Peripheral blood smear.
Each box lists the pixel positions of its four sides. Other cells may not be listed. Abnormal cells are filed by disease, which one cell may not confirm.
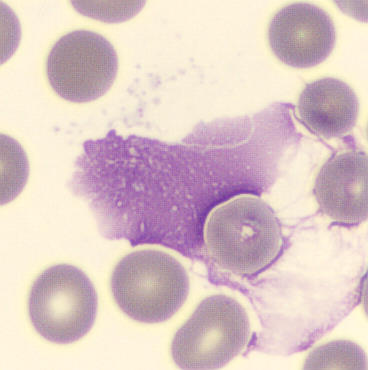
Lysed cell: left=65, top=77, right=297, bottom=251